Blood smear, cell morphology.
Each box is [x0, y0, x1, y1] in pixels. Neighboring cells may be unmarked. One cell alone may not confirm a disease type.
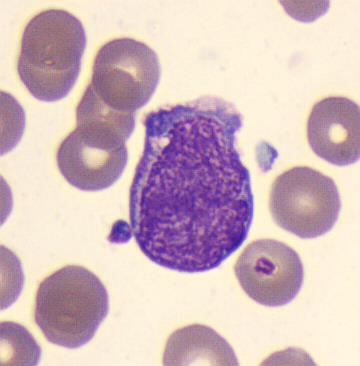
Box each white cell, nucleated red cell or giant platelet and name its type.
Mantle cell lymphoma cell: [125, 96, 256, 273]